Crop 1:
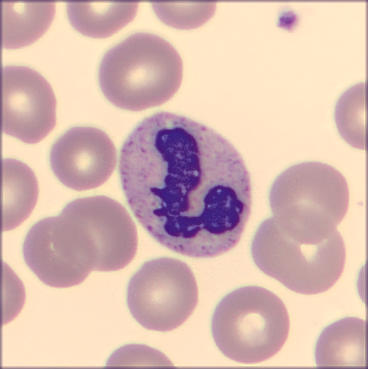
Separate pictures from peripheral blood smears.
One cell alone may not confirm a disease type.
Neutrophil.
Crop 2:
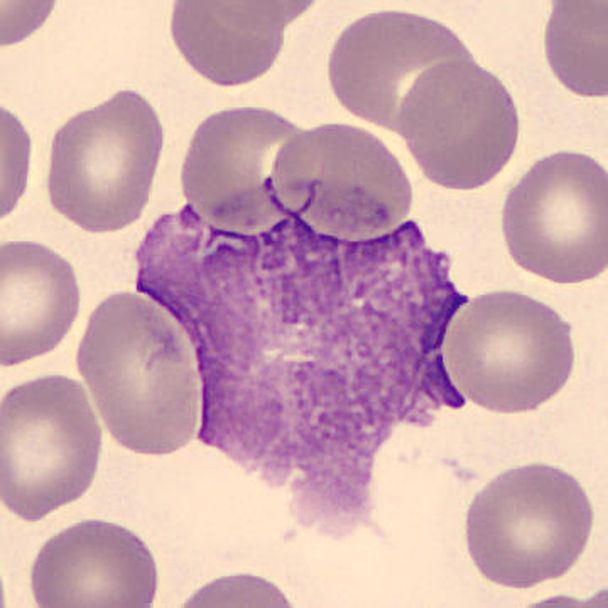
Lysed cell.
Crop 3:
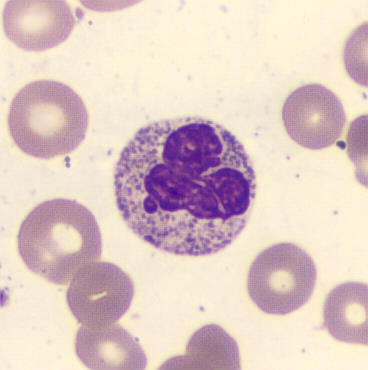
Neutrophil.